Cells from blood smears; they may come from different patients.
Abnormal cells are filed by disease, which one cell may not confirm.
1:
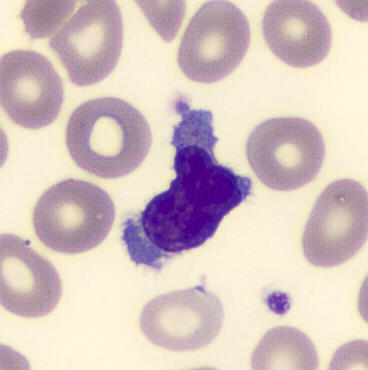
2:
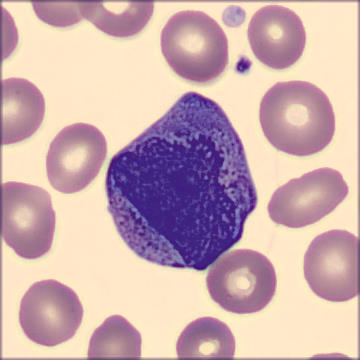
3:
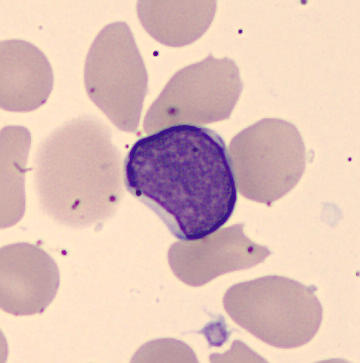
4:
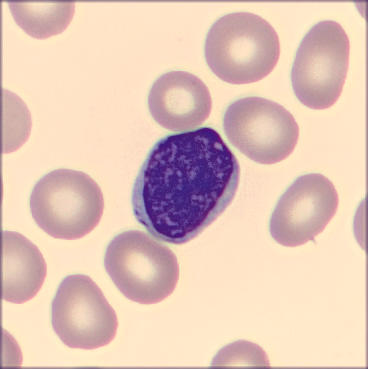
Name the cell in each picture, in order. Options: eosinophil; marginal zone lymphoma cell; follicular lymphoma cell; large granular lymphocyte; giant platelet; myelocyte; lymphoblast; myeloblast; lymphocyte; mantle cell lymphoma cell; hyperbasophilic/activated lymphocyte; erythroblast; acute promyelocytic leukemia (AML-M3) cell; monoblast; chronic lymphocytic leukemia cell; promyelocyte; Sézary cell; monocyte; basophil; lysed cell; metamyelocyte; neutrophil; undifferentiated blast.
1: lymphocyte
2: acute promyelocytic leukemia (AML-M3) cell
3: lymphocyte
4: chronic lymphocytic leukemia cell